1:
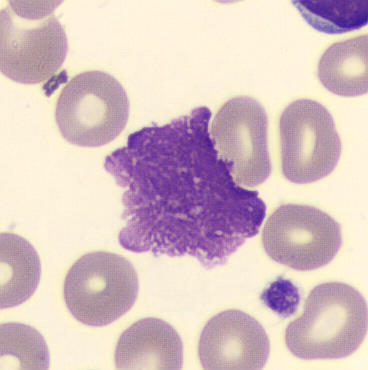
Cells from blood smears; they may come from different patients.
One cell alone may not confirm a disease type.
Lysed cell.
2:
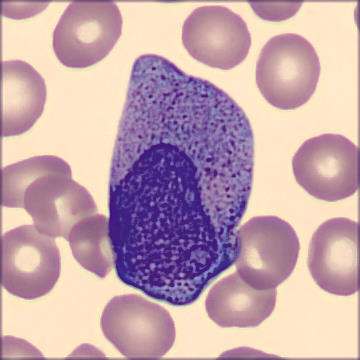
Acute promyelocytic leukemia (AML-M3) cell.
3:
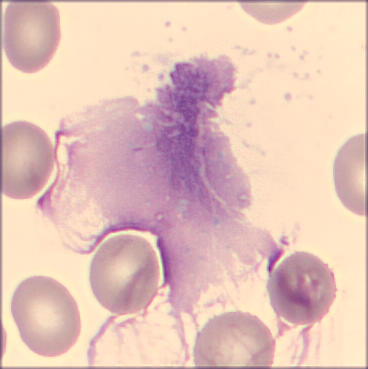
Lysed cell.
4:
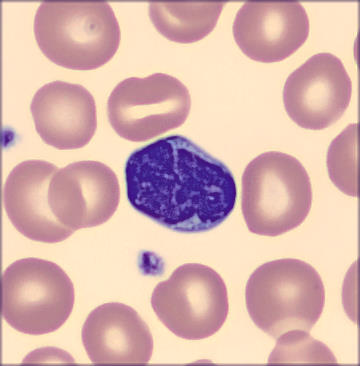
Follicular lymphoma cell.
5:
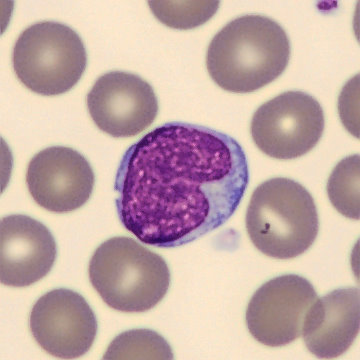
Follicular lymphoma cell.
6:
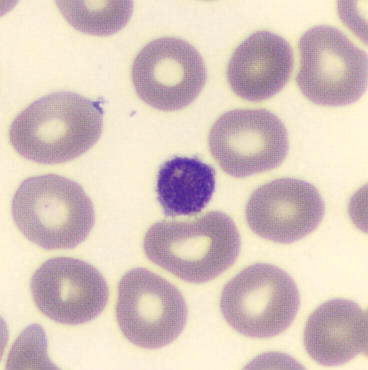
Giant platelet.
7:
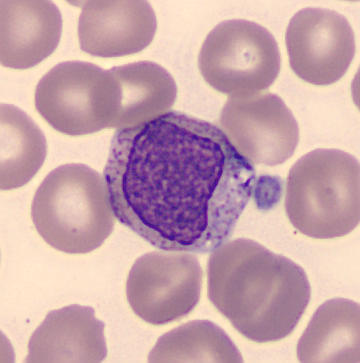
Myelocyte.
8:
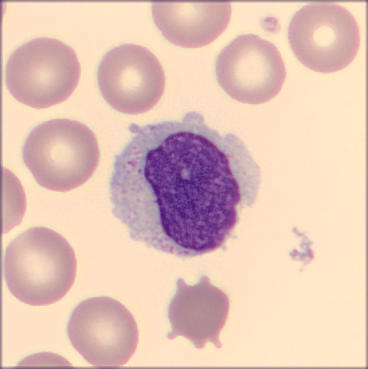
Lymphocyte.